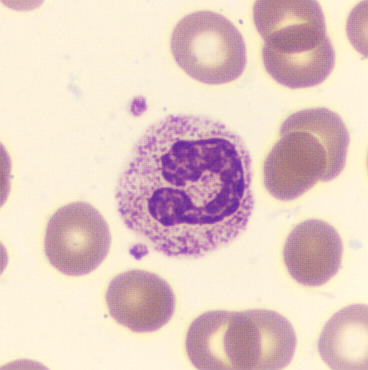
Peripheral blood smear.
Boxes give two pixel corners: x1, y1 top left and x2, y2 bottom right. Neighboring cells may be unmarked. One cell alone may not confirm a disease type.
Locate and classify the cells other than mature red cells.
Neutrophil: x1=114 y1=111 x2=258 y2=262